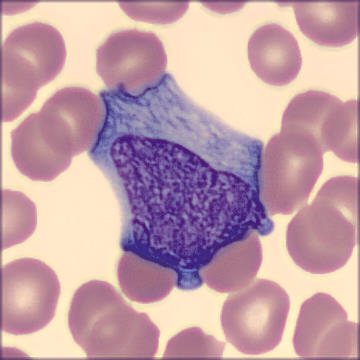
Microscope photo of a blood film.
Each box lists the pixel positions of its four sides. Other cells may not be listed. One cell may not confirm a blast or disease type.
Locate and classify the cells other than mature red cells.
Hyperbasophilic/activated lymphocyte: left=88, top=67, right=275, bottom=298